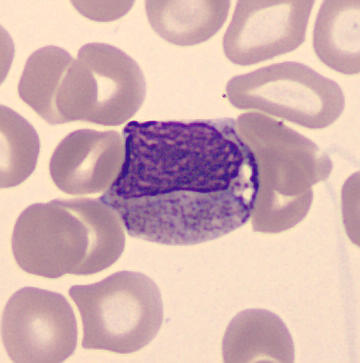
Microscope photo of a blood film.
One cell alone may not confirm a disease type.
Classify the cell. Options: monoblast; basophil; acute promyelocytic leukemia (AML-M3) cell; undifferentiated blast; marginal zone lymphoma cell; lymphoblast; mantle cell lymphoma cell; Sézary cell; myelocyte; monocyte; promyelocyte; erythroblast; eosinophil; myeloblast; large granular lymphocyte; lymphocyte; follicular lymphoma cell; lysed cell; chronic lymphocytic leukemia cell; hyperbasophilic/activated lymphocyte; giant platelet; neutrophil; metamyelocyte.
Myelocyte.